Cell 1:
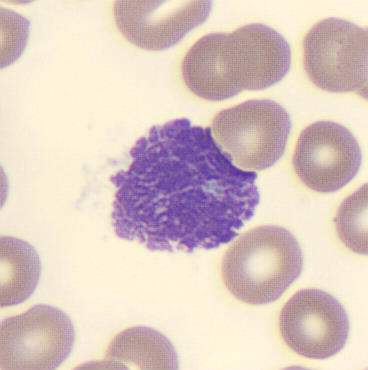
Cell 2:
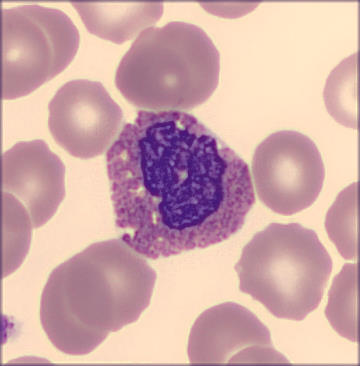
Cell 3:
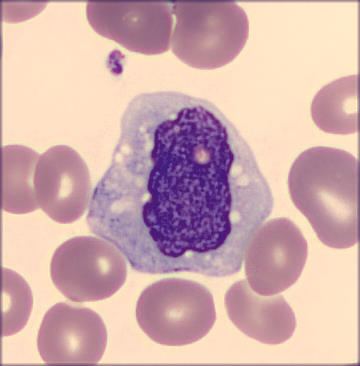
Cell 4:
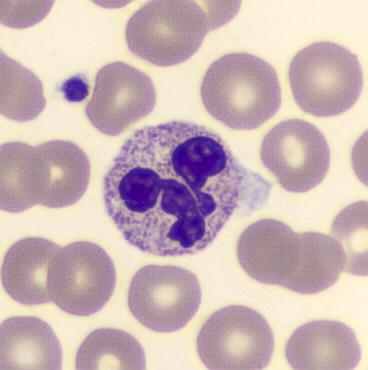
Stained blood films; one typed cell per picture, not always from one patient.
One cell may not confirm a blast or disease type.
Cell 1: lysed cell
Cell 2: eosinophil
Cell 3: monocyte
Cell 4: neutrophil